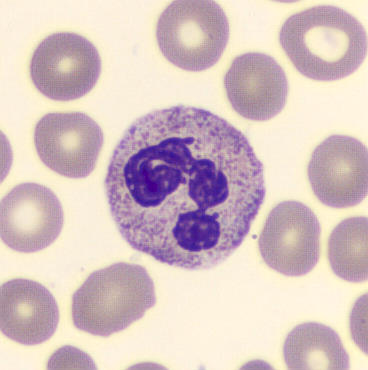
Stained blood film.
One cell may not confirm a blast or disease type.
Cell type: neutrophil.